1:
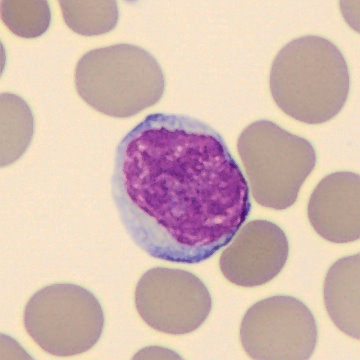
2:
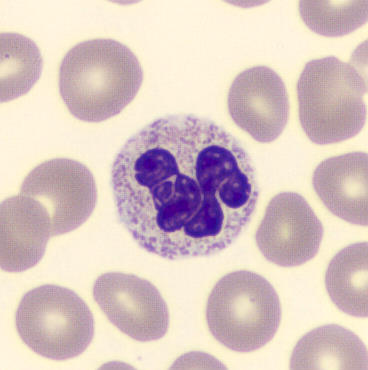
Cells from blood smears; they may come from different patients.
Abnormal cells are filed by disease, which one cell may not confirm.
1: chronic lymphocytic leukemia cell
2: neutrophil